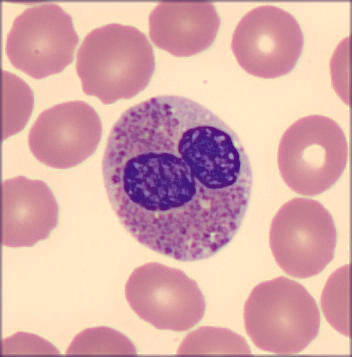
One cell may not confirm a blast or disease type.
Peripheral blood smear.
Eosinophil.